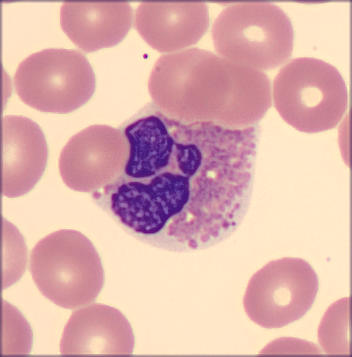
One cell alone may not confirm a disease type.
Blood smear, cell morphology.
Eosinophil.